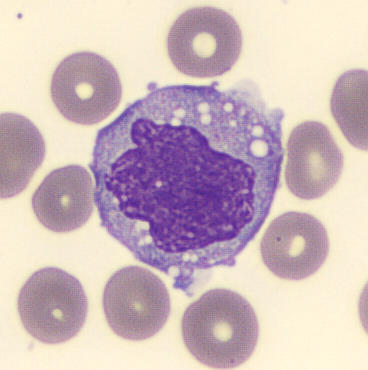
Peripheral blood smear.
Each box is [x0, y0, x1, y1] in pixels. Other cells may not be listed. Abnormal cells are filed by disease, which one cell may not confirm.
Monocyte: [87, 75, 285, 283]